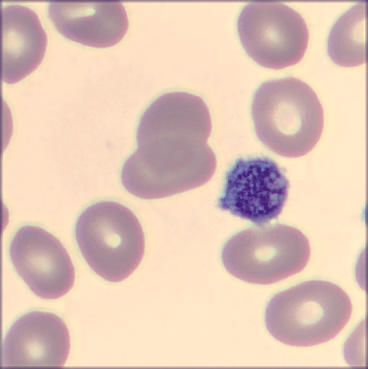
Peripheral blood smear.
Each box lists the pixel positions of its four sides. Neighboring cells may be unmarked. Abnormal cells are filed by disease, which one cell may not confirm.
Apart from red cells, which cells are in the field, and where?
Giant platelet: left=215, top=156, right=290, bottom=221